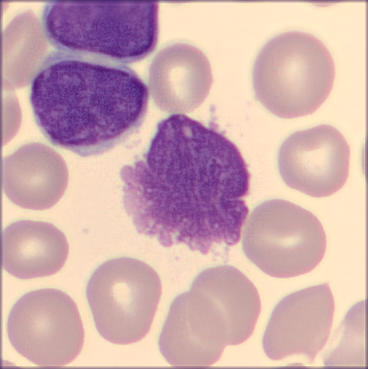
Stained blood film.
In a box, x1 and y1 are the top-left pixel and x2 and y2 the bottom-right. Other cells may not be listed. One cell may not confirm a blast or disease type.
Marginal zone lymphoma cell: x1=18 y1=53 x2=139 y2=150
Lysed cell: x1=120 y1=111 x2=250 y2=253